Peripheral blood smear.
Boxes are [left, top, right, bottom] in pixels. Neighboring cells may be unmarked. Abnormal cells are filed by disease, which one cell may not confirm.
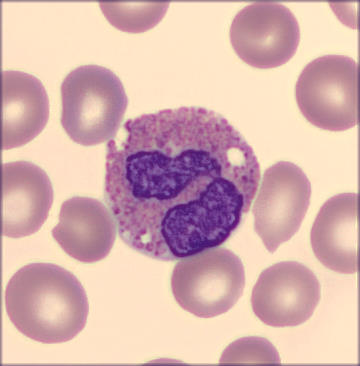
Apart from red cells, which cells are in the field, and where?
Eosinophil: [103, 105, 260, 262]